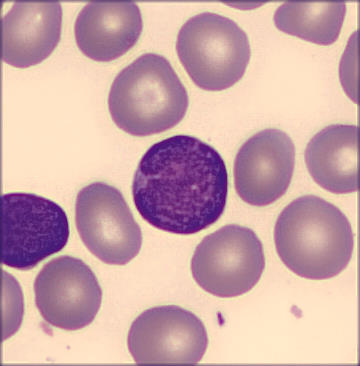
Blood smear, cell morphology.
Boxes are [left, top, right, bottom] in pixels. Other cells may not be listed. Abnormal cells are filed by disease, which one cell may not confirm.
Follicular lymphoma cell: [130, 134, 229, 236]